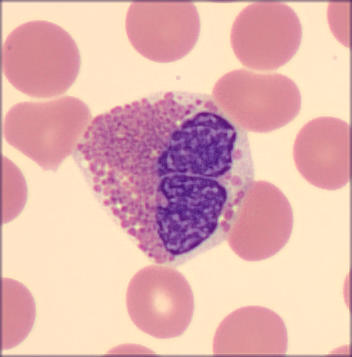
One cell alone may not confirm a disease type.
Peripheral blood smear.
Eosinophil.